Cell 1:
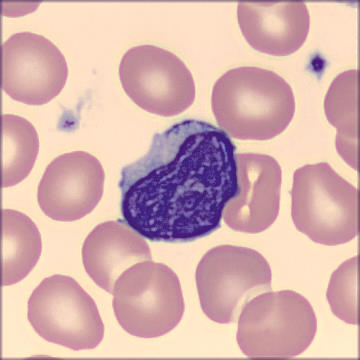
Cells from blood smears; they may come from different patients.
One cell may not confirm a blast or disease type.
Chronic lymphocytic leukemia cell.
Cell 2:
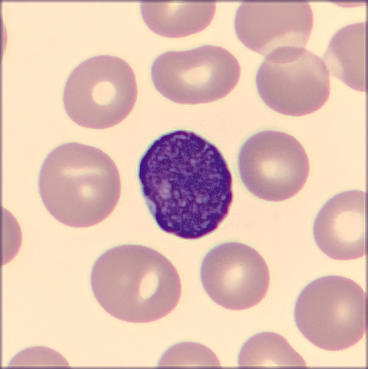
Lymphoblast.
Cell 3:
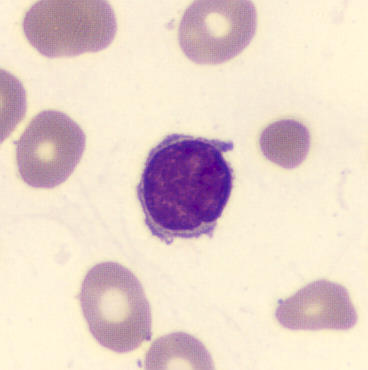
Lymphocyte.